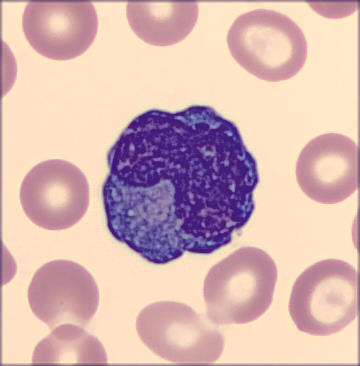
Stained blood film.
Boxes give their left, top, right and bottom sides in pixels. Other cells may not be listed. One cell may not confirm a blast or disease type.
left=98, top=103, right=258, bottom=265: hyperbasophilic/activated lymphocyte